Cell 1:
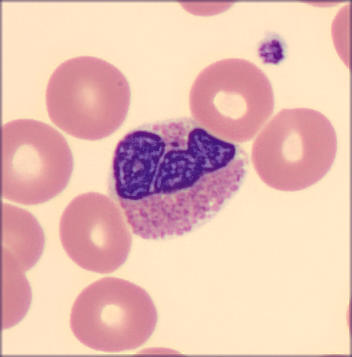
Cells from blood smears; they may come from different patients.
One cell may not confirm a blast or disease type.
Eosinophil.
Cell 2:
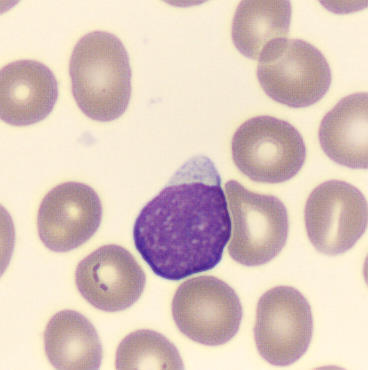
Lymphoblast.
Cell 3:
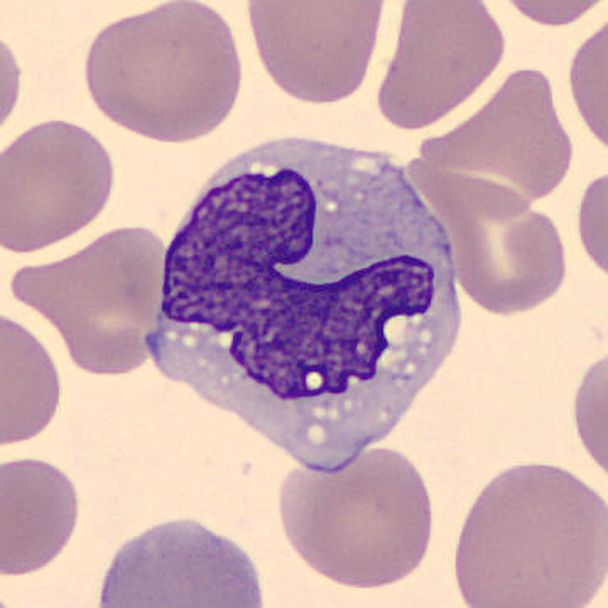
Monocyte.
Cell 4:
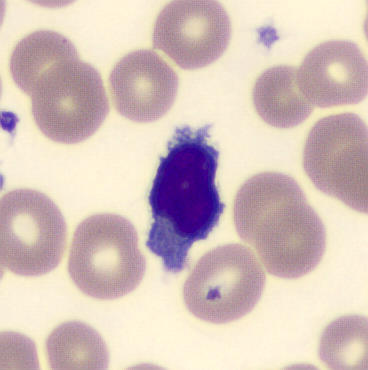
Lymphocyte.